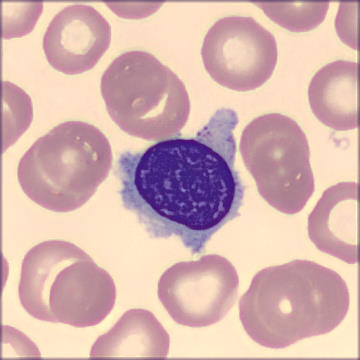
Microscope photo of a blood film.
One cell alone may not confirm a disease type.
This is a large granular lymphocyte.